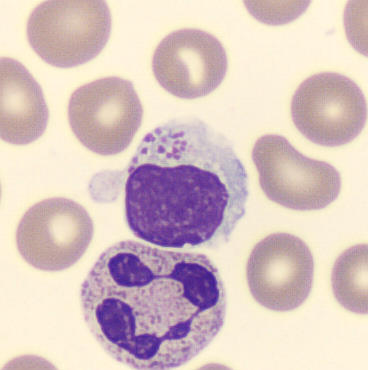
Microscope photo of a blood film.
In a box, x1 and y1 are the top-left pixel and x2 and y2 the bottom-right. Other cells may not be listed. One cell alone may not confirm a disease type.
Large granular lymphocyte: x1=123 y1=118 x2=250 y2=254